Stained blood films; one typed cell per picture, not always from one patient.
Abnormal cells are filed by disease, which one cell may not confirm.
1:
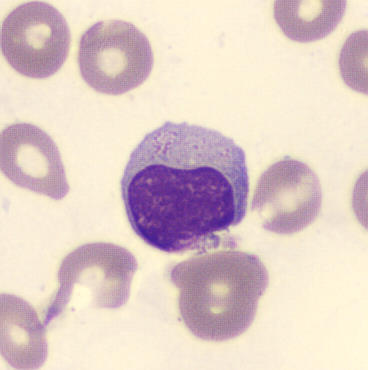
Large granular lymphocyte.
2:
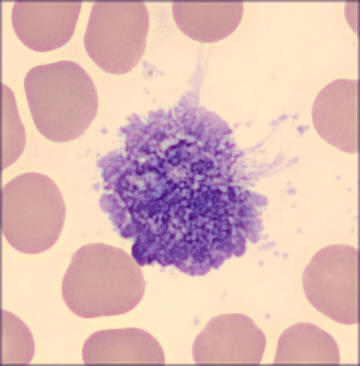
Lysed cell.
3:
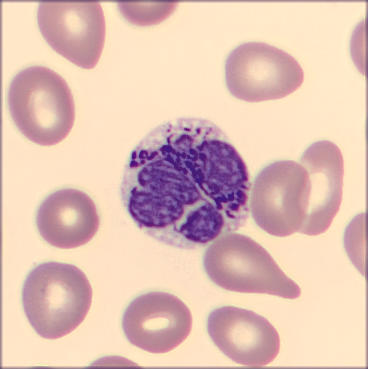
Basophil.